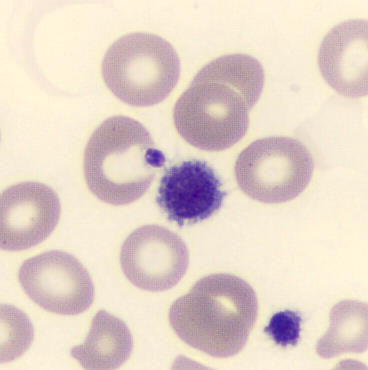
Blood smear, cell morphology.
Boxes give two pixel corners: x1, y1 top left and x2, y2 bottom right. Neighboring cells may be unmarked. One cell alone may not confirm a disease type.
Giant platelet: x1=154 y1=158 x2=225 y2=226